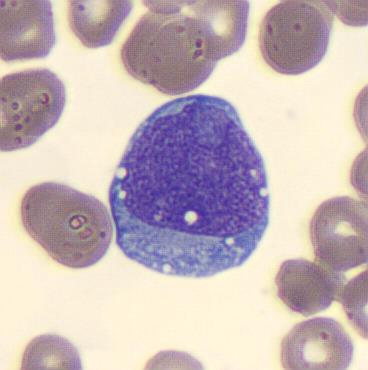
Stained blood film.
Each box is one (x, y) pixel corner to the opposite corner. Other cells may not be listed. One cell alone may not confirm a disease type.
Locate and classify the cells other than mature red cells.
Monoblast: (106, 88) to (274, 283)